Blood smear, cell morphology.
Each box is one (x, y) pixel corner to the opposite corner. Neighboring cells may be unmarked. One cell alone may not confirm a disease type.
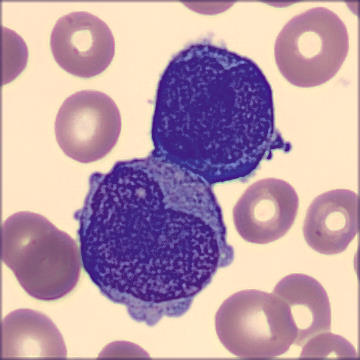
Acute promyelocytic leukemia (AML-M3) cell: (72, 152) to (234, 325)
Acute promyelocytic leukemia (AML-M3) cell: (148, 38) to (278, 184)